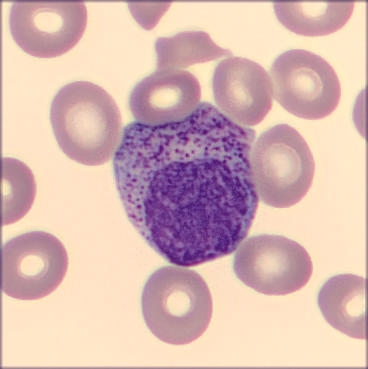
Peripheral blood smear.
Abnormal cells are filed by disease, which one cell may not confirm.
This is a myelocyte.